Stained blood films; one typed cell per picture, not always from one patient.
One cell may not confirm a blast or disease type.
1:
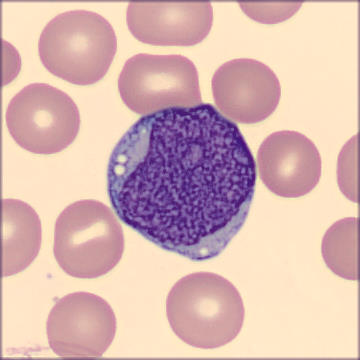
Undifferentiated blast.
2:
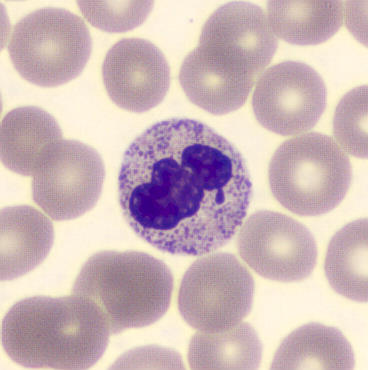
Neutrophil.
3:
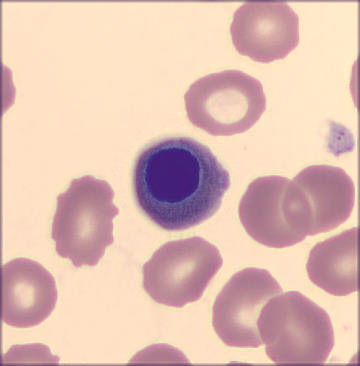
Erythroblast.
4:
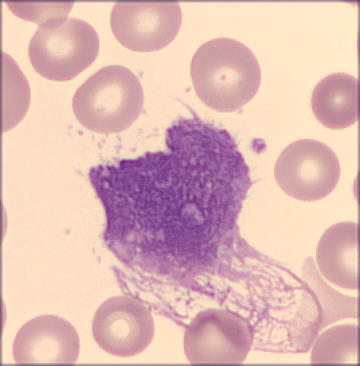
Lysed cell.